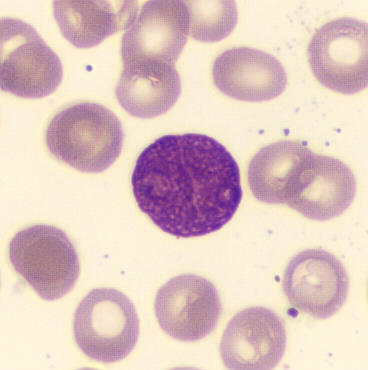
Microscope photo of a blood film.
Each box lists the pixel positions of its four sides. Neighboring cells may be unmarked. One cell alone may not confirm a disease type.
left=128, top=128, right=243, bottom=241: lymphoblast